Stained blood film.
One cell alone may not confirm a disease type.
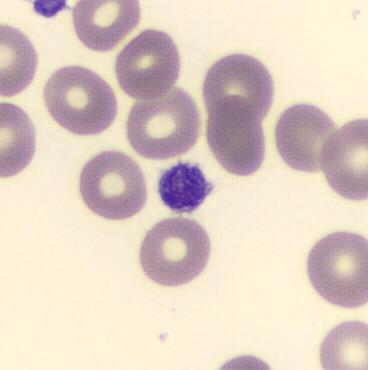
The cell is a giant platelet.